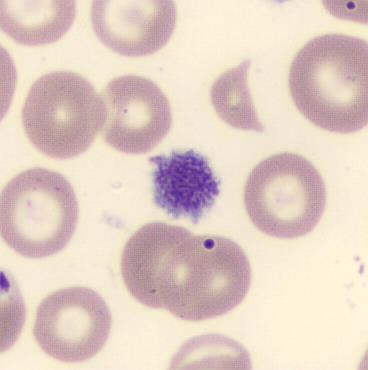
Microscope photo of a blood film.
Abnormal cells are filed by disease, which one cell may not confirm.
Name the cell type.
Giant platelet.